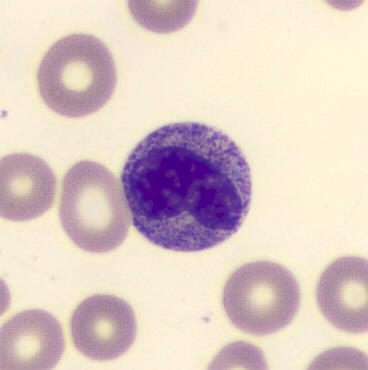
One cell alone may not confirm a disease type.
Microscope photo of a blood film.
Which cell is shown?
This is a metamyelocyte.